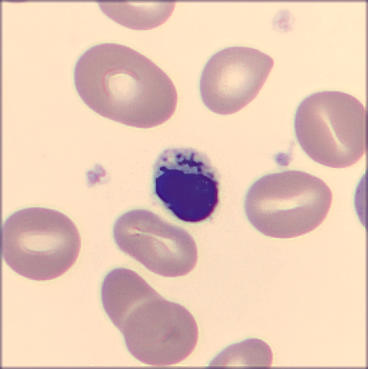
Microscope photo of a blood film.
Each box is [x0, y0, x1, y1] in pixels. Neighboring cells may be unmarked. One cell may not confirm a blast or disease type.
[149, 146, 224, 222]: erythroblast